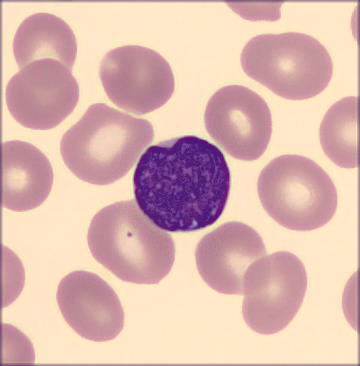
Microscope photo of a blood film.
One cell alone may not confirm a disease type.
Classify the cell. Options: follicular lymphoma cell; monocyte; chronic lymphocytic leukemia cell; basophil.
The cell is a follicular lymphoma cell.